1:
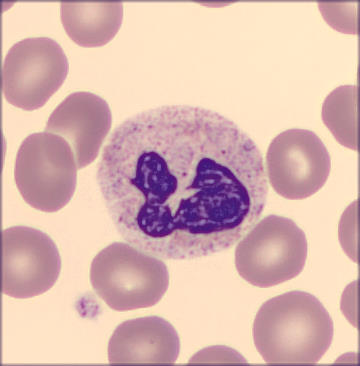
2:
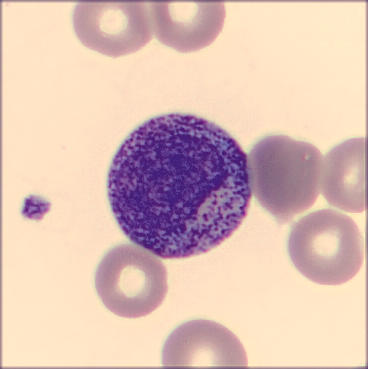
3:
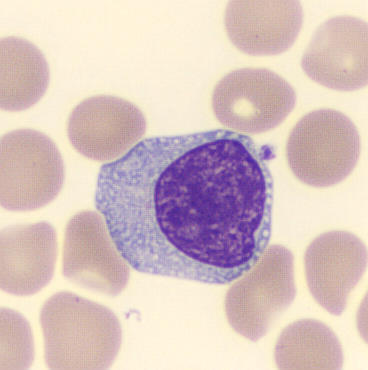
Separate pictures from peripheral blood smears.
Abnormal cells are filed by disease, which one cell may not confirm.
1: neutrophil
2: myelocyte
3: hyperbasophilic/activated lymphocyte